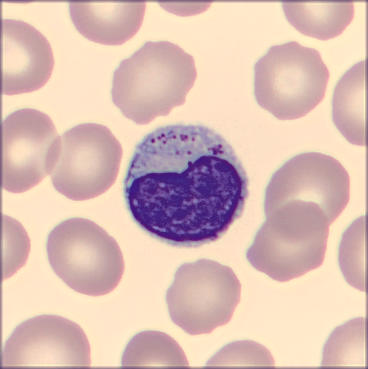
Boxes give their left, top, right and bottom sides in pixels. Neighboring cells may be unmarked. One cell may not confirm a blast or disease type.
Microscope photo of a blood film.
left=122, top=121, right=250, bottom=249: large granular lymphocyte